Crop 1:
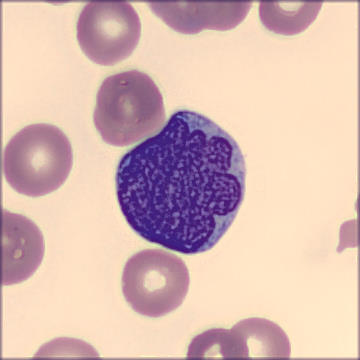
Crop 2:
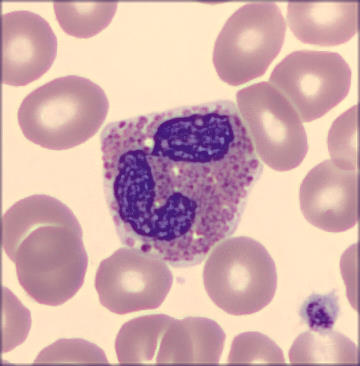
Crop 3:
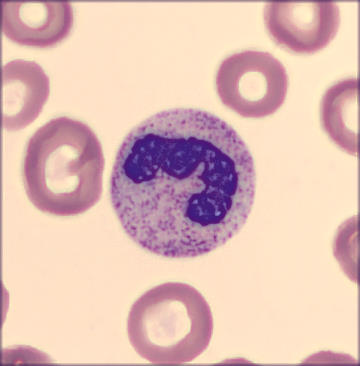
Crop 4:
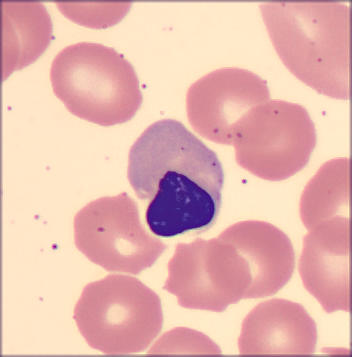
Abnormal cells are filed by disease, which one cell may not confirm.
Separate pictures from peripheral blood smears.
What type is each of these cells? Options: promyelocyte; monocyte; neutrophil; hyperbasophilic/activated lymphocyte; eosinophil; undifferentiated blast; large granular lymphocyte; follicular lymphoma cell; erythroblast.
Crop 1: undifferentiated blast
Crop 2: eosinophil
Crop 3: neutrophil
Crop 4: erythroblast